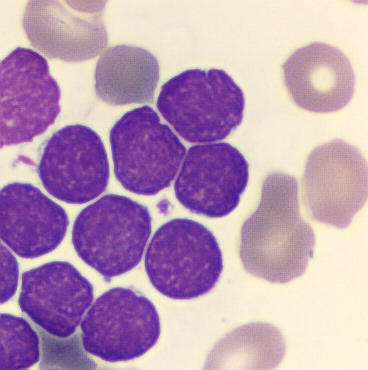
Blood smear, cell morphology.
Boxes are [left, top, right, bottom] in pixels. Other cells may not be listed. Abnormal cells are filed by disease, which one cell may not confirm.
Monoblast: [0, 48, 71, 145]
Follicular lymphoma cell: [0, 180, 67, 258]
Follicular lymphoma cell: [11, 255, 86, 325]
Follicular lymphoma cell: [35, 118, 100, 197]
Follicular lymphoma cell: [81, 296, 146, 349]
Follicular lymphoma cell: [83, 186, 158, 265]
Follicular lymphoma cell: [105, 82, 202, 195]
Follicular lymphoma cell: [120, 204, 234, 301]
Follicular lymphoma cell: [155, 64, 247, 143]
Follicular lymphoma cell: [174, 141, 250, 218]
10 cells are marked: follicular lymphoma cell (9) and monoblast (1).